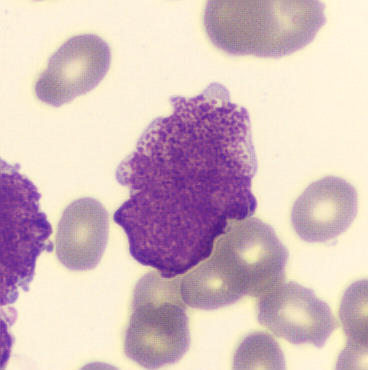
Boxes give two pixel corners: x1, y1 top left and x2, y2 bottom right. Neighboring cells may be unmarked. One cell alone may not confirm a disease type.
Blood smear, cell morphology.
Acute promyelocytic leukemia (AML-M3) cell: x1=113 y1=83 x2=261 y2=279